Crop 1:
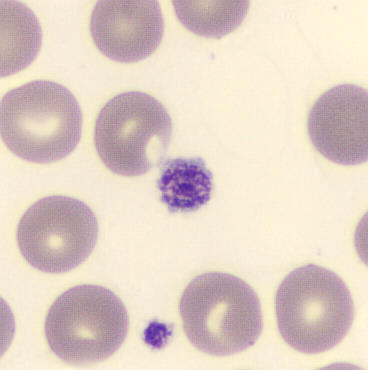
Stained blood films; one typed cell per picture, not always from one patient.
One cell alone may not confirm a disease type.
Giant platelet.
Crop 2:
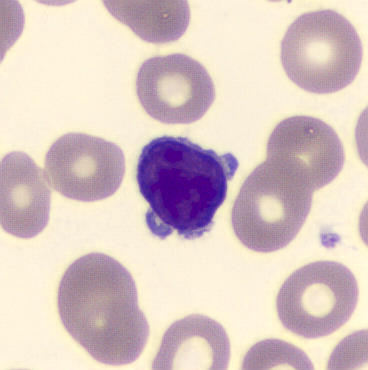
Sézary cell.